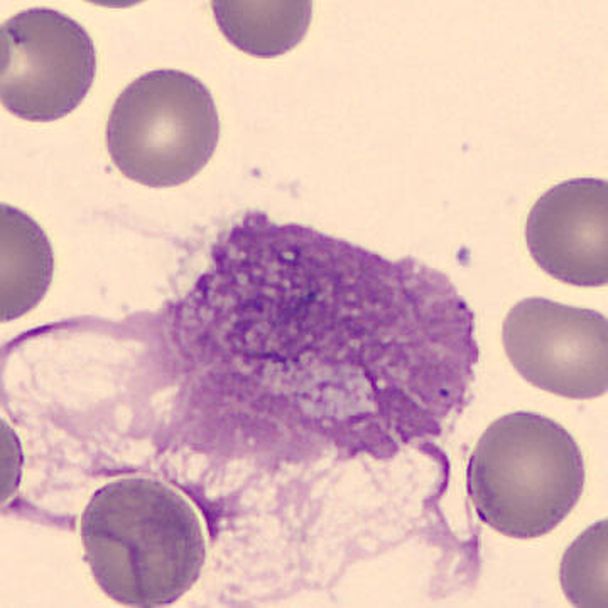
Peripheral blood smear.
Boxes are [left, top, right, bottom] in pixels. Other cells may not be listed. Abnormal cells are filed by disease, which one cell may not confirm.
Lysed cell: [166, 199, 608, 593]